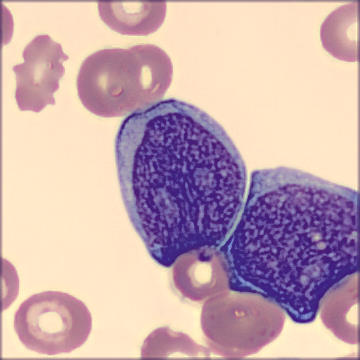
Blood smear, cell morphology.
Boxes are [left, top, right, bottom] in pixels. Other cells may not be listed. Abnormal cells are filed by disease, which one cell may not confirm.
[113, 98, 247, 272]: undifferentiated blast
[220, 166, 358, 323]: undifferentiated blast